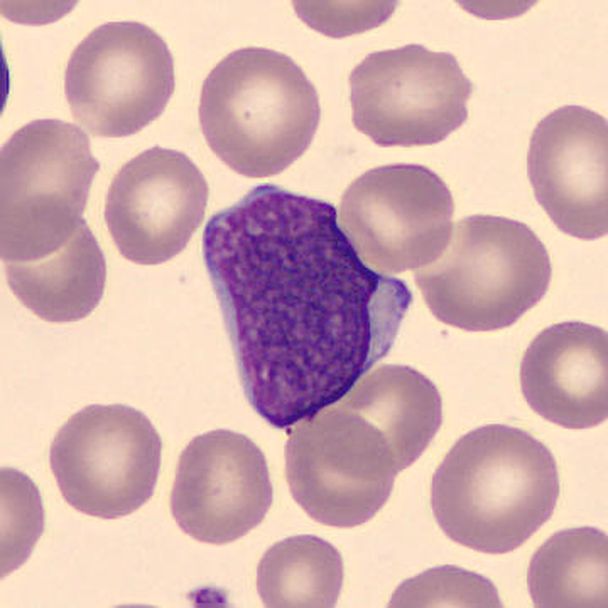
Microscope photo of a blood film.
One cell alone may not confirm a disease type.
Undifferentiated blast.